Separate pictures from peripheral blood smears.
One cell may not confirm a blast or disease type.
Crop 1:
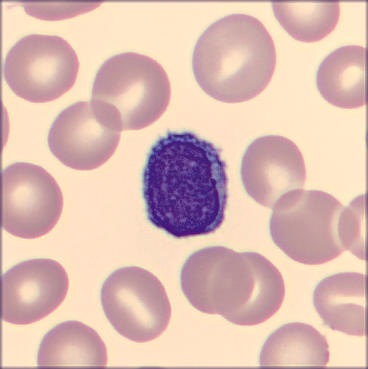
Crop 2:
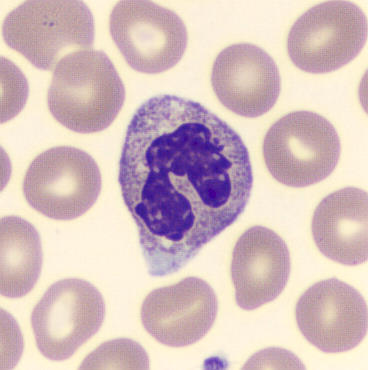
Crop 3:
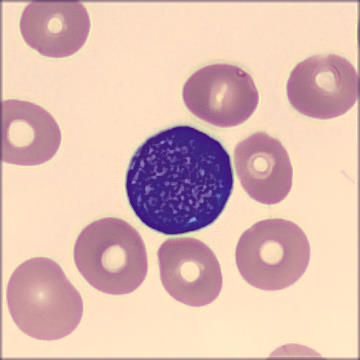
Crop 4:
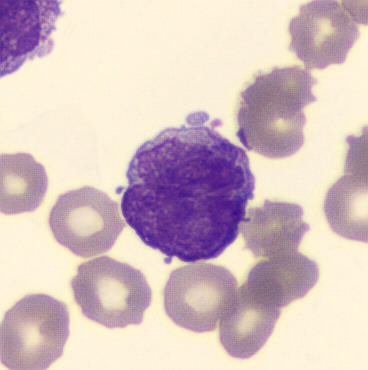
Crop 1: lymphocyte
Crop 2: neutrophil
Crop 3: lymphoblast
Crop 4: acute promyelocytic leukemia (AML-M3) cell